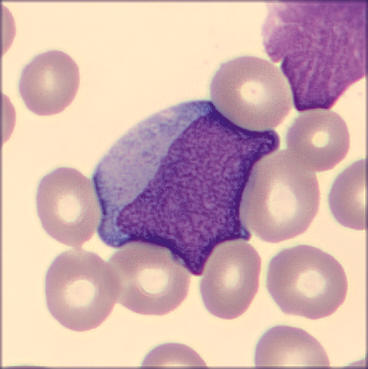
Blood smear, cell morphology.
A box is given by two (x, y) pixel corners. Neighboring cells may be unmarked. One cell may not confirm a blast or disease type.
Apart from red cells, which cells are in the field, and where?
Myeloblast: (91, 99)-(280, 276)